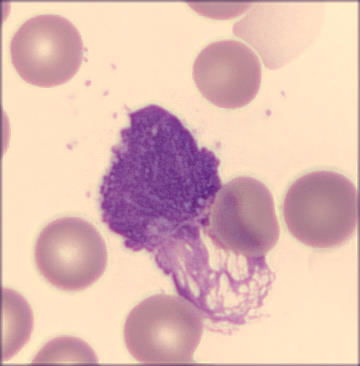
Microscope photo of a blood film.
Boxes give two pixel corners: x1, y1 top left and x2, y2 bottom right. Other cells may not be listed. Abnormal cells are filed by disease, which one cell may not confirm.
Lysed cell: x1=97 y1=104 x2=222 y2=258